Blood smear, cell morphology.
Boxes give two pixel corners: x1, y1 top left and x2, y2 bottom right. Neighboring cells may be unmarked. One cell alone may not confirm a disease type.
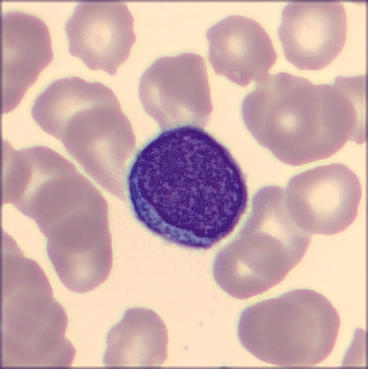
Lymphocyte: x1=124 y1=123 x2=250 y2=251